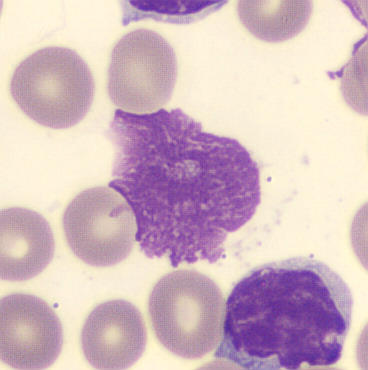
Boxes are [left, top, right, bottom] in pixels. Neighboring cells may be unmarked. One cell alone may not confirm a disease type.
Stained blood film.
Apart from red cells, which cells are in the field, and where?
Lysed cell: [106, 105, 261, 268]
Chronic lymphocytic leukemia cell: [207, 266, 345, 370]